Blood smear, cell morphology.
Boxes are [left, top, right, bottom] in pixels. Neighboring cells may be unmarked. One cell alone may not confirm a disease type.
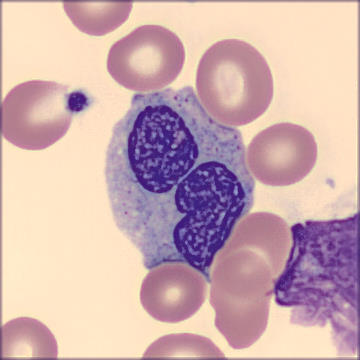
[102, 82, 255, 284]: monocyte